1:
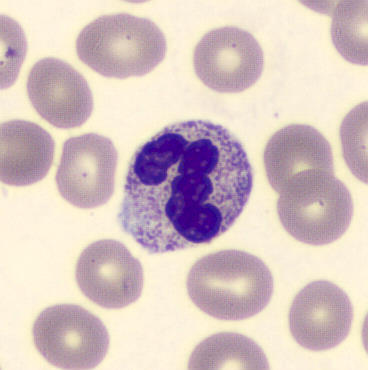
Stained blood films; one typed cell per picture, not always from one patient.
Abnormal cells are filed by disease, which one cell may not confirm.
Neutrophil.
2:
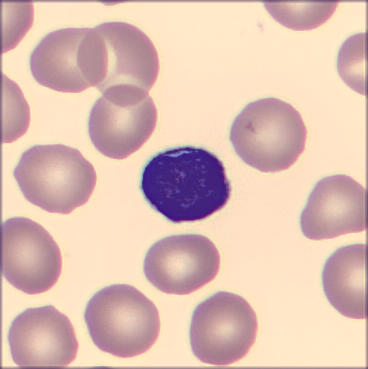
Lymphocyte.
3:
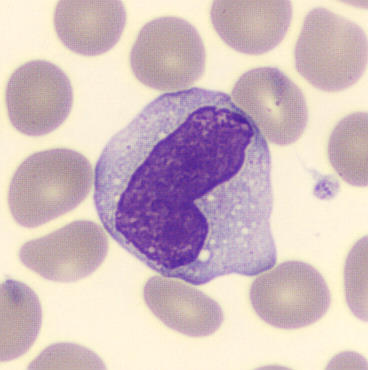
Monocyte.